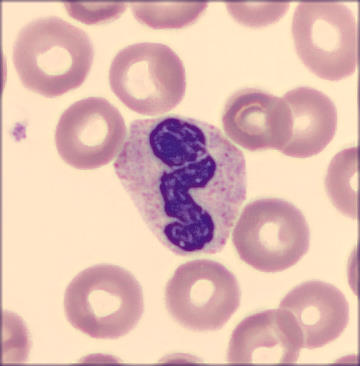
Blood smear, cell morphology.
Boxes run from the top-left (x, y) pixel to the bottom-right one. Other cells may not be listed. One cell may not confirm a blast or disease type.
(113, 114) to (247, 257): neutrophil